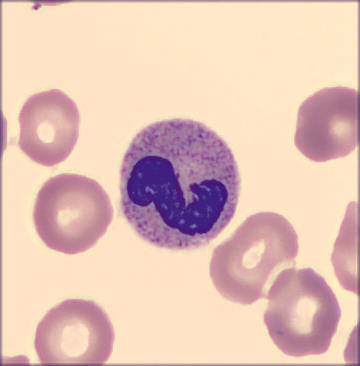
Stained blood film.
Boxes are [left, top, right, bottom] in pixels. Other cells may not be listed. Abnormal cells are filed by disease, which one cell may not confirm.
Neutrophil: [117, 118, 241, 252]